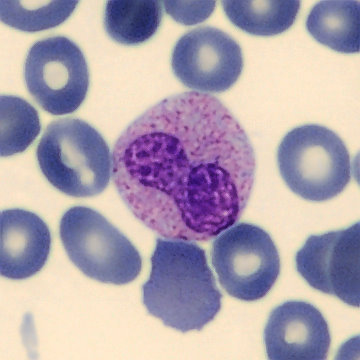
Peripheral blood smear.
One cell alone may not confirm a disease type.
Cell type: neutrophil.